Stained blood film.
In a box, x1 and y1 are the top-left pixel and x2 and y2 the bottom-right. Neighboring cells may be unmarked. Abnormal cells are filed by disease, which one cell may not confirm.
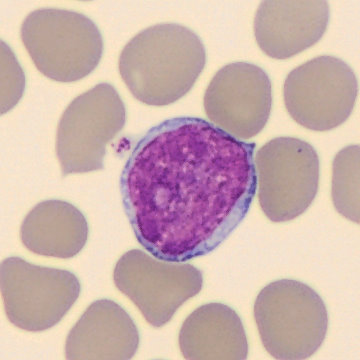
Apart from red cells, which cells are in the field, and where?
Chronic lymphocytic leukemia cell: x1=118 y1=114 x2=260 y2=267